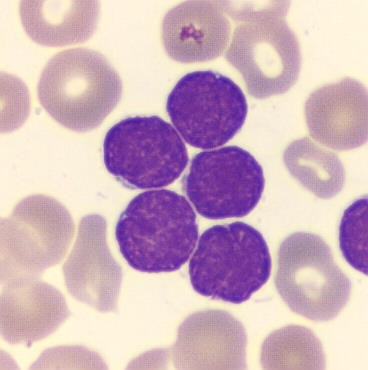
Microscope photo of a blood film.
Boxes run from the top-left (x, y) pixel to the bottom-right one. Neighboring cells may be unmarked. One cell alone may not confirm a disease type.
4 cells are marked: follicular lymphoma cell (4).
Follicular lymphoma cell: (99, 114) to (186, 190)
Follicular lymphoma cell: (164, 68) to (249, 148)
Follicular lymphoma cell: (183, 144) to (267, 220)
Follicular lymphoma cell: (188, 220) to (271, 305)